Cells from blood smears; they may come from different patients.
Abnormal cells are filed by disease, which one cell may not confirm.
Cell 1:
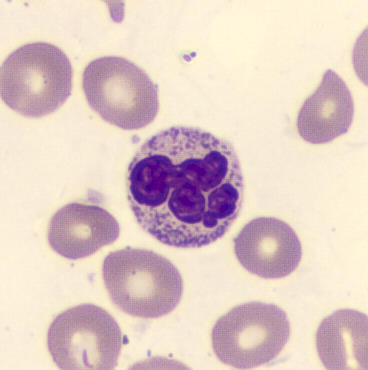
Neutrophil.
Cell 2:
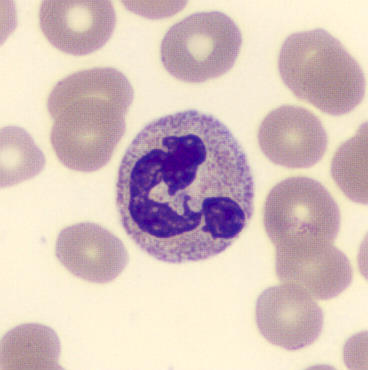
Neutrophil.
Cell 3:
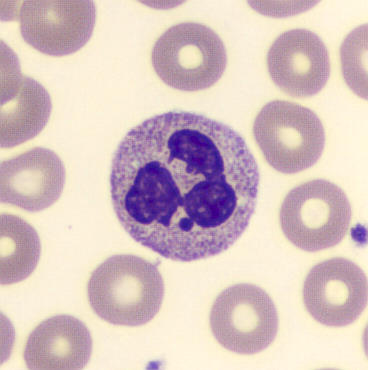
Neutrophil.